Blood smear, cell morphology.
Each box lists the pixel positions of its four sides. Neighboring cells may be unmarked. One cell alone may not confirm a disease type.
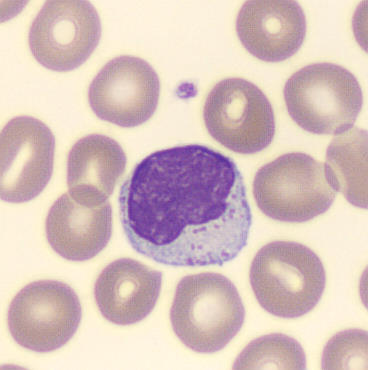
Large granular lymphocyte: left=118, top=141, right=254, bottom=270